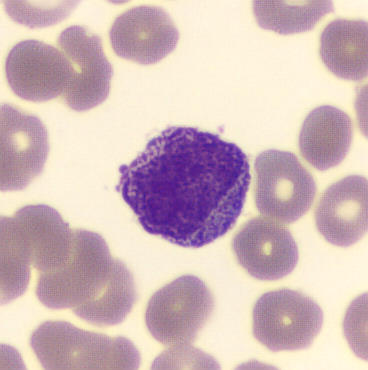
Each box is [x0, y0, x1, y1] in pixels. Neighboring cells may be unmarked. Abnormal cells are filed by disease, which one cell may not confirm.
Blood smear, cell morphology.
Acute promyelocytic leukemia (AML-M3) cell: [116, 123, 254, 251]